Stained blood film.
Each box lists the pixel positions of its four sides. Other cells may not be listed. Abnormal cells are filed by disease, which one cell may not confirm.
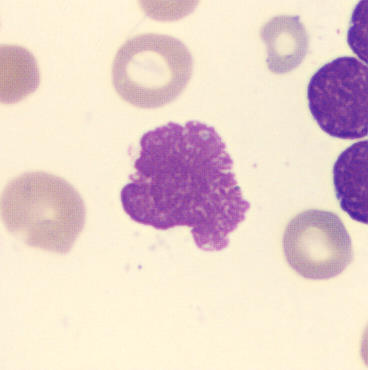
left=120, top=116, right=247, bottom=251: lysed cell